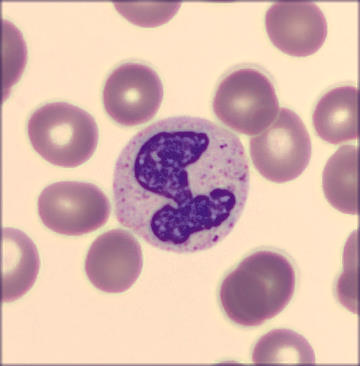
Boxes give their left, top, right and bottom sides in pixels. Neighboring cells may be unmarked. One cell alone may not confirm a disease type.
Microscope photo of a blood film.
Neutrophil: left=109, top=114, right=251, bottom=257